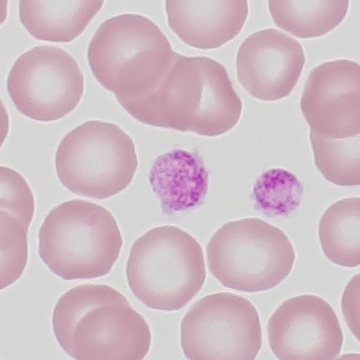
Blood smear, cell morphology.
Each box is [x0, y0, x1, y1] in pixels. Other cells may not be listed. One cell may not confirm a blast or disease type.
Giant platelet: [147, 145, 210, 214]